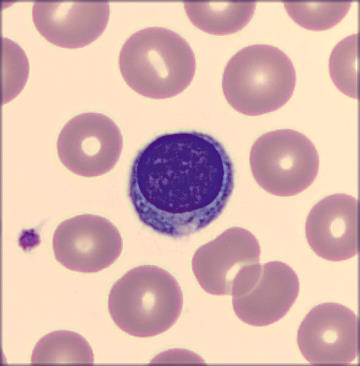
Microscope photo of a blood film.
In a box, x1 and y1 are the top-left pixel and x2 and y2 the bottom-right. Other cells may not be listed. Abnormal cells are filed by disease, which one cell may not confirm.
Lymphocyte: x1=126 y1=127 x2=235 y2=239